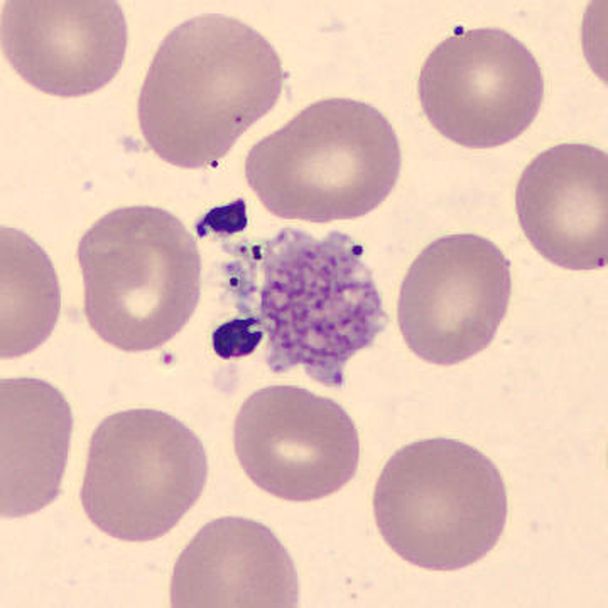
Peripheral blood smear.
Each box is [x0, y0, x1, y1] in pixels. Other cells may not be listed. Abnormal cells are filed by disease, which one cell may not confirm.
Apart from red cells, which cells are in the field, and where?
Giant platelet: [229, 218, 385, 384]